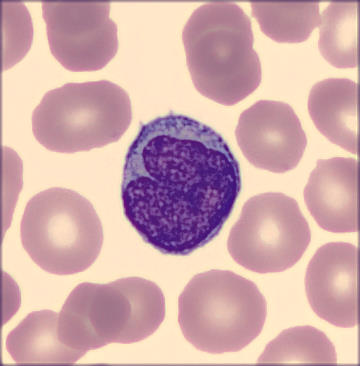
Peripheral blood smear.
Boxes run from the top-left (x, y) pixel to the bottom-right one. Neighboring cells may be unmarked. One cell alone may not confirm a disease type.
(120, 111) to (242, 257): follicular lymphoma cell